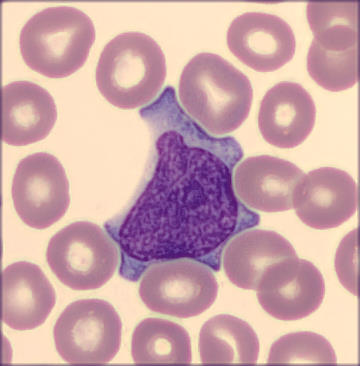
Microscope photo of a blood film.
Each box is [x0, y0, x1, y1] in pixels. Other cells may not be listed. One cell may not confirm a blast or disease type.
Hyperbasophilic/activated lymphocyte: [101, 88, 255, 285]